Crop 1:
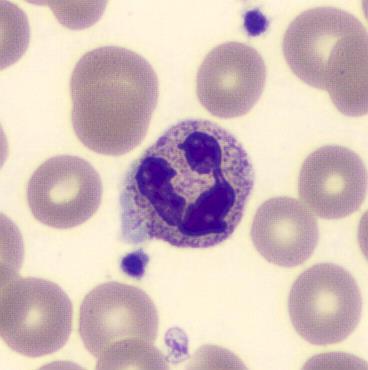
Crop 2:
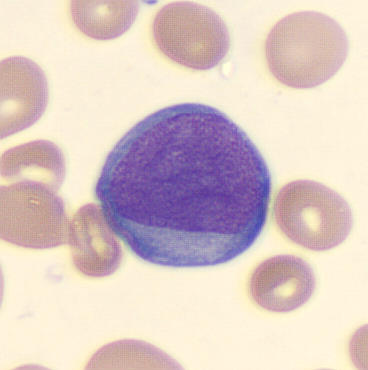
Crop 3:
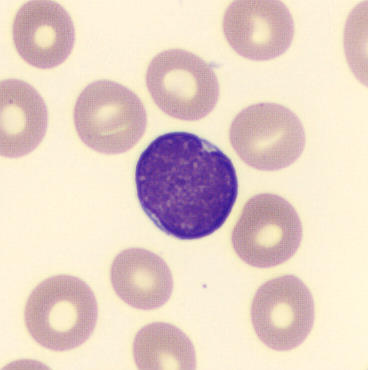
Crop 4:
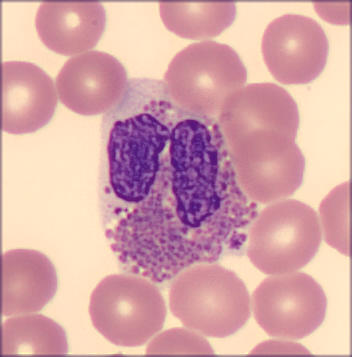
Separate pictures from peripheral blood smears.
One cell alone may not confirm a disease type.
Crop 1: neutrophil
Crop 2: myeloblast
Crop 3: mantle cell lymphoma cell
Crop 4: eosinophil